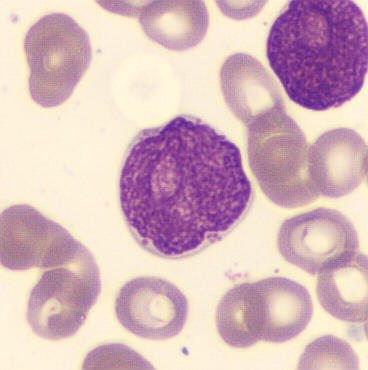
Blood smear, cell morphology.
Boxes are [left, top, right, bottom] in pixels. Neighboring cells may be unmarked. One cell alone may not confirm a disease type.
[113, 113, 254, 262]: lymphoblast
[264, 0, 367, 112]: lymphoblast